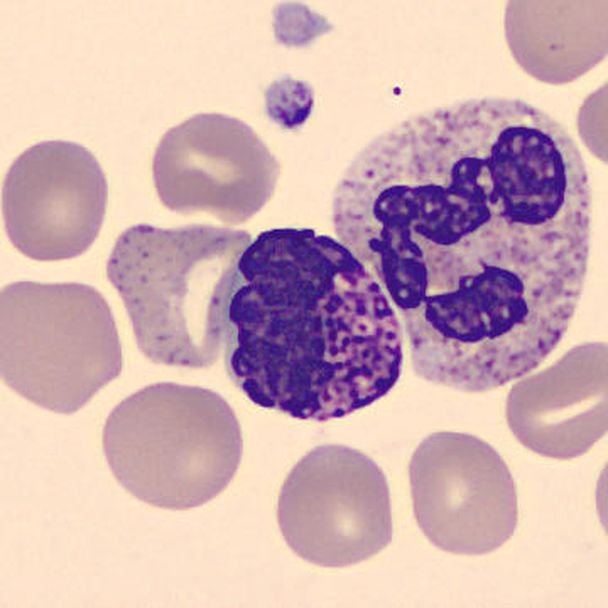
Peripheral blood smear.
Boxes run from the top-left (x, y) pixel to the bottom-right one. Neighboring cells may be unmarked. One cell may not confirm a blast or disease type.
Basophil: (203, 221) to (431, 445)